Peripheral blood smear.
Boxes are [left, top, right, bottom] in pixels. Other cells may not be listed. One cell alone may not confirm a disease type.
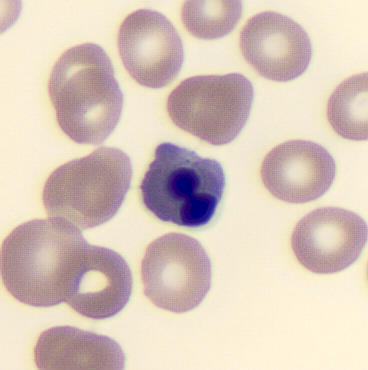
Erythroblast: [138, 140, 229, 228]